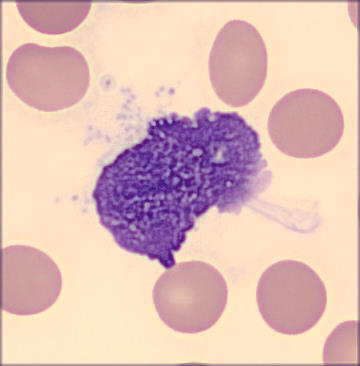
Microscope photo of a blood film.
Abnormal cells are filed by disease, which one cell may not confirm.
Lysed cell.